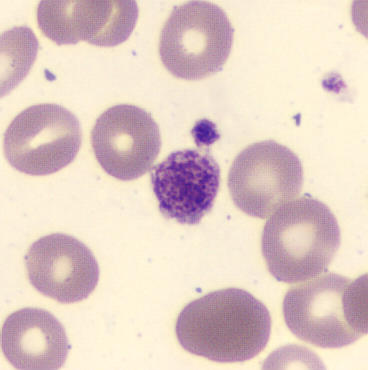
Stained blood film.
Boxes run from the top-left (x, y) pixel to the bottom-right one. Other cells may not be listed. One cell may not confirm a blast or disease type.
(150, 148) to (222, 225): giant platelet